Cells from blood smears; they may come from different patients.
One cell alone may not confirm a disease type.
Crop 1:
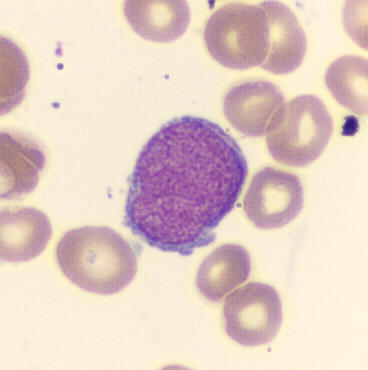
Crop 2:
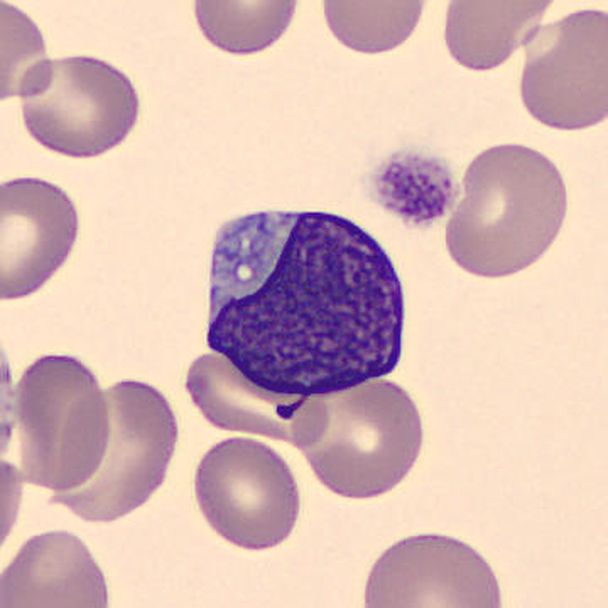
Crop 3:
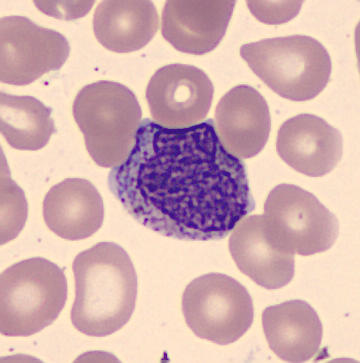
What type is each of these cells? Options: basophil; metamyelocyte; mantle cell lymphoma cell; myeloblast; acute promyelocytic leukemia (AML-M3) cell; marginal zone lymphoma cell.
Crop 1: acute promyelocytic leukemia (AML-M3) cell
Crop 2: myeloblast
Crop 3: metamyelocyte